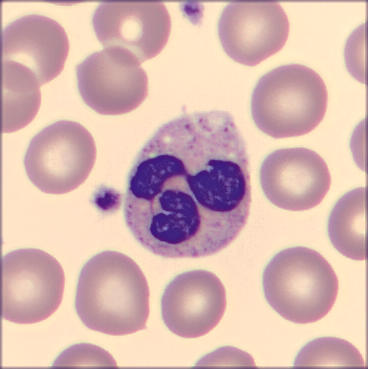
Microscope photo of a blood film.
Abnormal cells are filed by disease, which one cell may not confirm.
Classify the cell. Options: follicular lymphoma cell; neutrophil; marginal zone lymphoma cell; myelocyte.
The cell is a neutrophil.